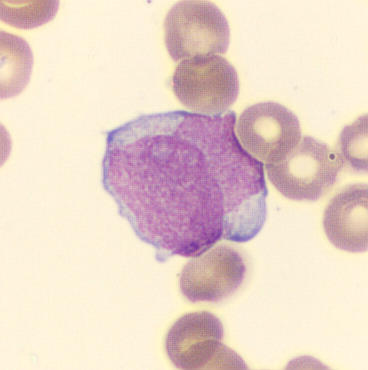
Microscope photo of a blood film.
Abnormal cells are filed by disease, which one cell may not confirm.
Acute promyelocytic leukemia (AML-M3) cell.